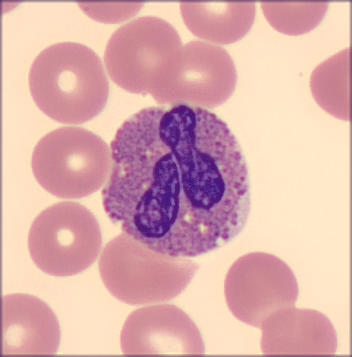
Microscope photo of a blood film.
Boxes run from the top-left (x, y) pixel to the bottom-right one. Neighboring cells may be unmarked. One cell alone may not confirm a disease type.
Eosinophil: (100, 102) to (252, 259)